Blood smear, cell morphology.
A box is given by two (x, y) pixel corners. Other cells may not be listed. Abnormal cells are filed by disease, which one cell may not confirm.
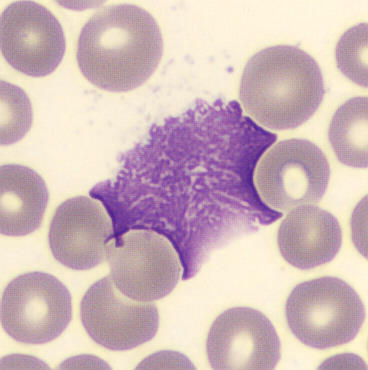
Lysed cell: (92, 97)-(281, 283)